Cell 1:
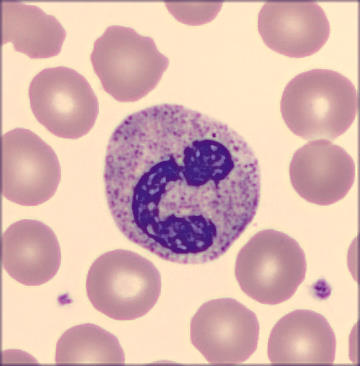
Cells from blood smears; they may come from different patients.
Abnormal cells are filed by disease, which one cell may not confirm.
Neutrophil.
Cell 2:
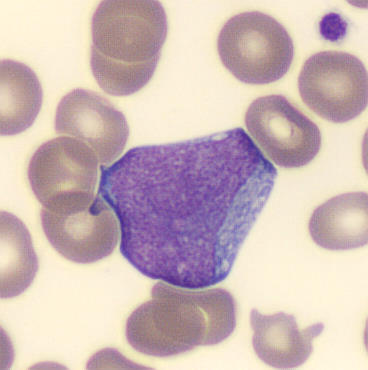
Undifferentiated blast.
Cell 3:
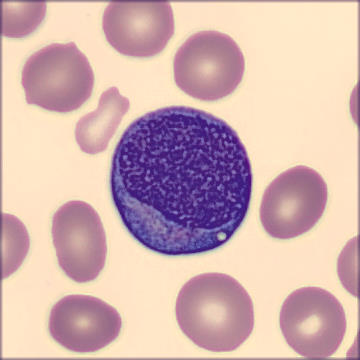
Acute promyelocytic leukemia (AML-M3) cell.
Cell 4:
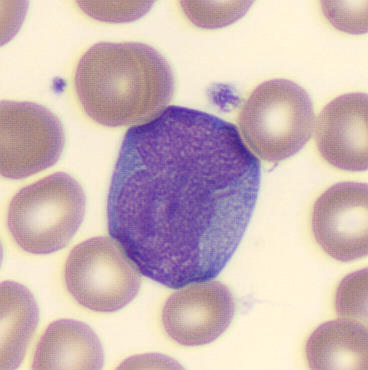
Myeloblast.